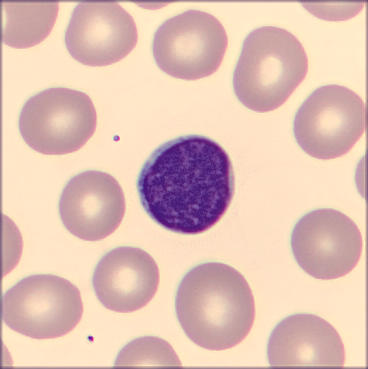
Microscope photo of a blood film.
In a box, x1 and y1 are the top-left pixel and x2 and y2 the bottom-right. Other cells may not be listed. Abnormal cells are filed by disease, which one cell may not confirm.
Chronic lymphocytic leukemia cell: x1=135 y1=132 x2=235 y2=235